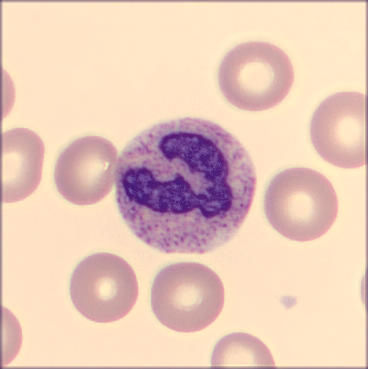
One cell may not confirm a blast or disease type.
Blood smear, cell morphology.
This is a neutrophil.